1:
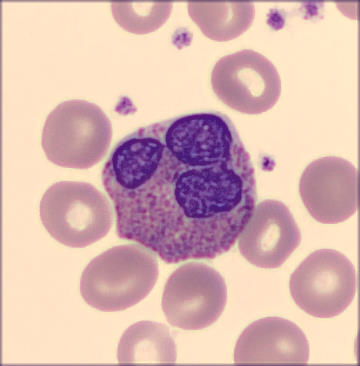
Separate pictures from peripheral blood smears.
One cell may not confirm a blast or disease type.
Eosinophil.
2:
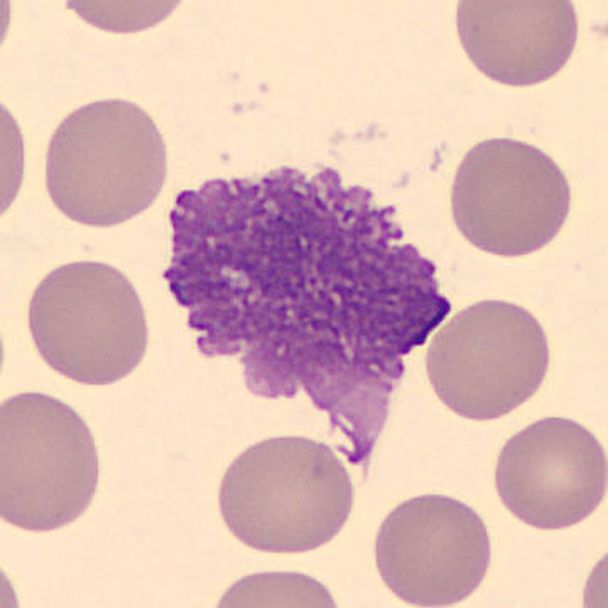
Lysed cell.